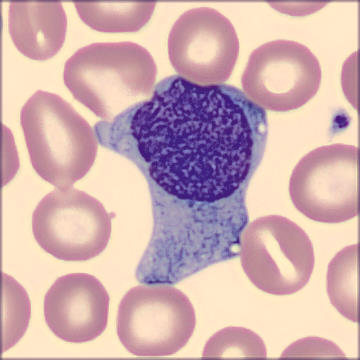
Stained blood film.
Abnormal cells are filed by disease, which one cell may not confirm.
Large granular lymphocyte.